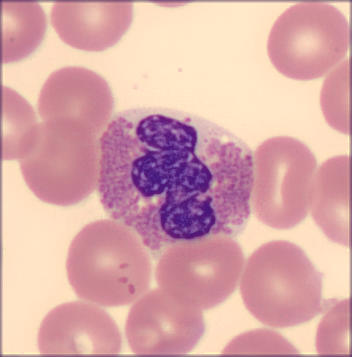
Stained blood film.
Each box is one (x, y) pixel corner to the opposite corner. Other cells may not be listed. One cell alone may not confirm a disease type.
Eosinophil: (96, 102) to (253, 253)